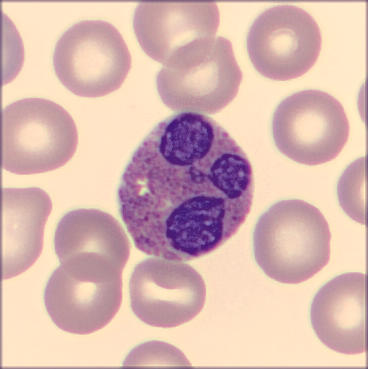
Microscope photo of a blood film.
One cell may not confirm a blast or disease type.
The cell is an eosinophil.